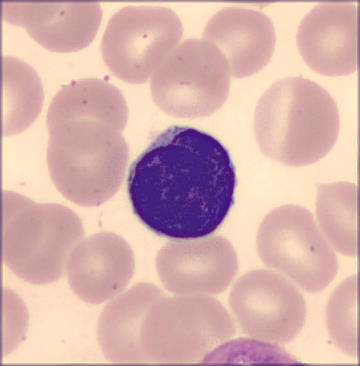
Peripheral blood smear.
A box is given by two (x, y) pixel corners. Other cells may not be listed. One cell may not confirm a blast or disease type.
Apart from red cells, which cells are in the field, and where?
Sézary cell: (127, 122)-(238, 239)